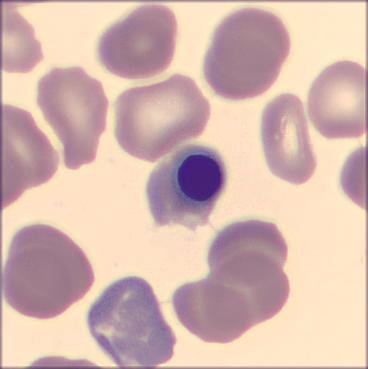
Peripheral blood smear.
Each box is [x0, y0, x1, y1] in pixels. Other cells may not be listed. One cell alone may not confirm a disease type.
[144, 142, 228, 228]: erythroblast